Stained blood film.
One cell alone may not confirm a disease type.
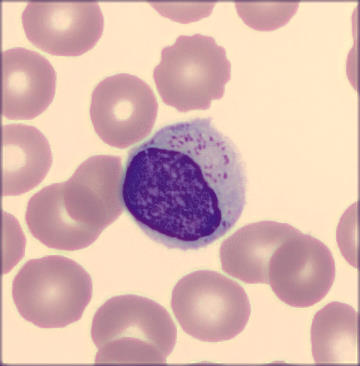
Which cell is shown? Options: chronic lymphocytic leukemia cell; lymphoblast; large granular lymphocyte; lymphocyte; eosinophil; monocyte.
This is a large granular lymphocyte.